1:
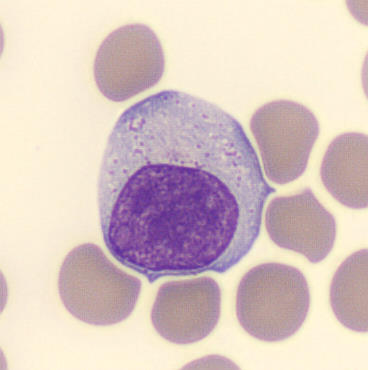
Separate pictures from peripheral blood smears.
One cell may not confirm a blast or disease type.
Large granular lymphocyte.
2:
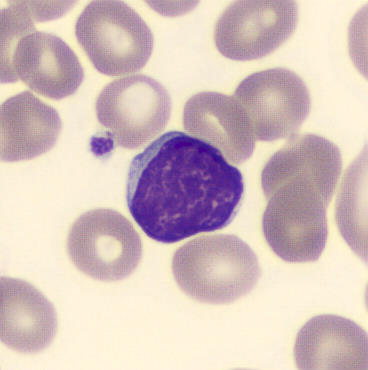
Marginal zone lymphoma cell.
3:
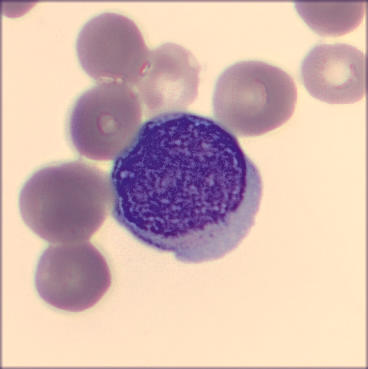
Myeloblast.
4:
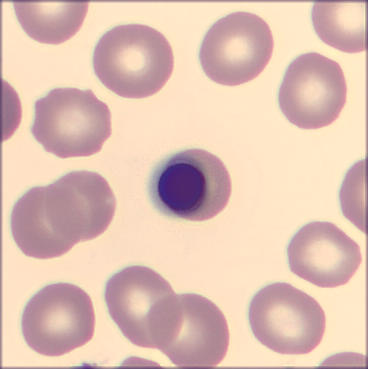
Erythroblast.